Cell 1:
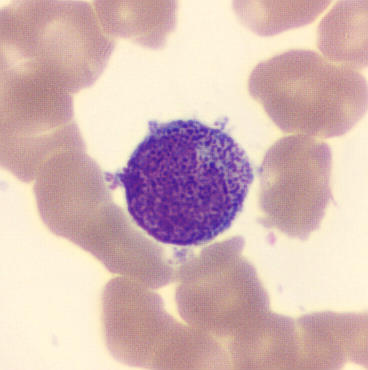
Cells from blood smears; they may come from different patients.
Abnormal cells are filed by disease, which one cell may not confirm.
Myeloblast.
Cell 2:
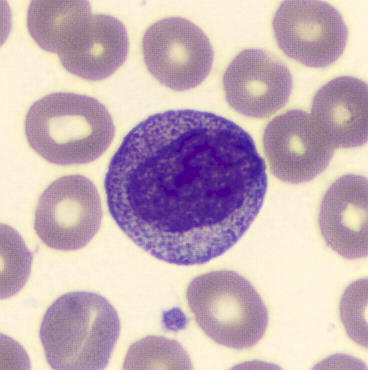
Promyelocyte.
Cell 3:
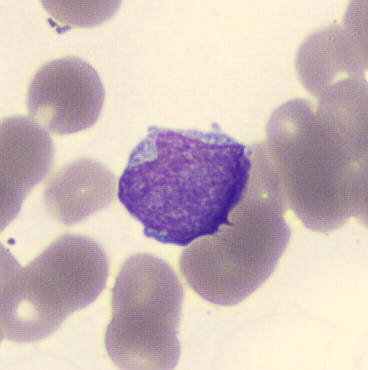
Undifferentiated blast.